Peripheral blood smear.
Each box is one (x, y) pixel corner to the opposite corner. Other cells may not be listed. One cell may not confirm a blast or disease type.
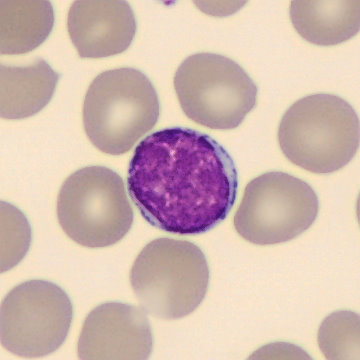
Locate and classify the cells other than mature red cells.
Chronic lymphocytic leukemia cell: (125, 124) to (240, 236)